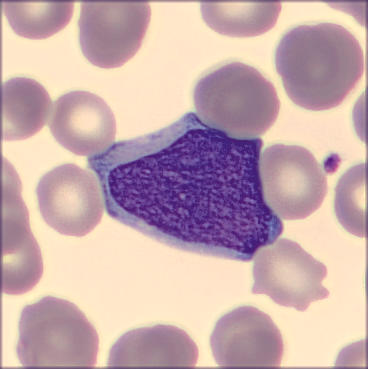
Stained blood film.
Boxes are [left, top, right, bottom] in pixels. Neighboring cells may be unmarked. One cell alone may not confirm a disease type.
Myeloblast: [88, 110, 283, 262]